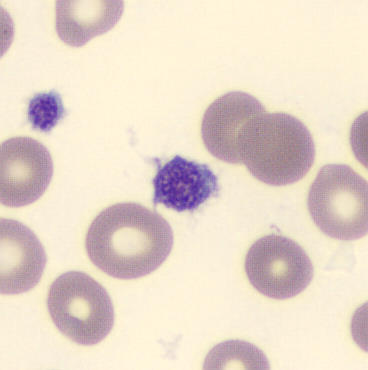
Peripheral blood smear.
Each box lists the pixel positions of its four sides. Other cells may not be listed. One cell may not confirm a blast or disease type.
left=144, top=145, right=236, bottom=215: giant platelet